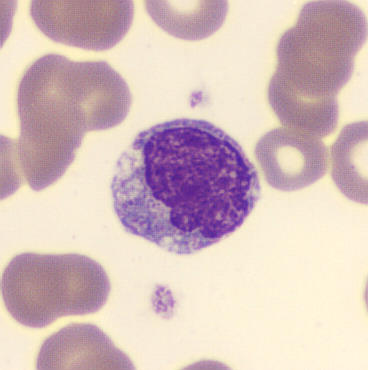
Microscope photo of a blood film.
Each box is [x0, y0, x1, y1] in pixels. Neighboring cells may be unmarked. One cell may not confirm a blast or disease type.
Monocyte: [108, 116, 262, 258]